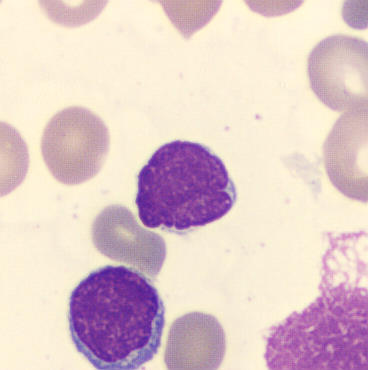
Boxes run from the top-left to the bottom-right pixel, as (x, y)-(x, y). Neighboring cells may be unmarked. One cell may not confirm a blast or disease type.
Stained blood film.
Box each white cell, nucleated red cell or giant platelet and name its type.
Follicular lymphoma cell: (65, 263)-(167, 370)
Follicular lymphoma cell: (133, 135)-(239, 236)
Lysed cell: (267, 242)-(368, 370)
3 cells are marked: follicular lymphoma cell (2) and lysed cell (1).